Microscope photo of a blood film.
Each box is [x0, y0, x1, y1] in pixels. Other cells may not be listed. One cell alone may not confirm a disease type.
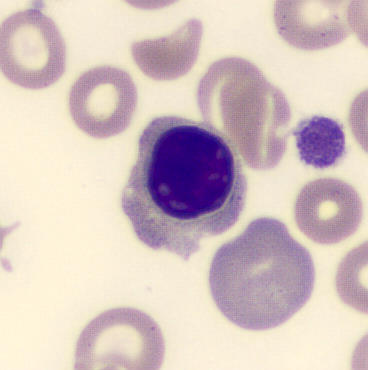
[118, 115, 248, 259]: erythroblast